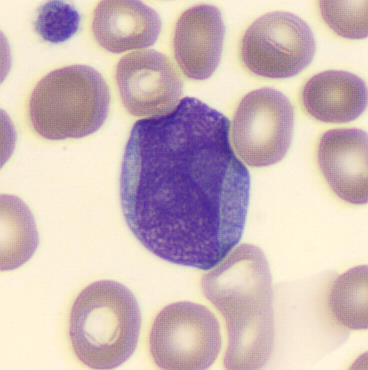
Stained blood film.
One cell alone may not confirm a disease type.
Myeloblast.